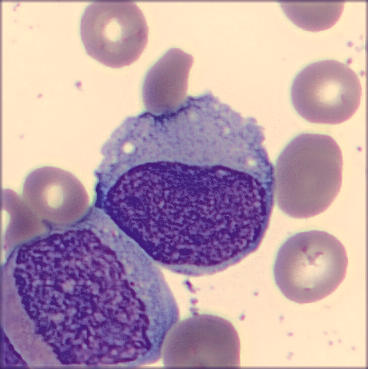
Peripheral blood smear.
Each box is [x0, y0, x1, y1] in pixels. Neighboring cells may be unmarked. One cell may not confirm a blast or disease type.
Monoblast: [2, 208, 176, 369]
Monoblast: [92, 90, 272, 276]